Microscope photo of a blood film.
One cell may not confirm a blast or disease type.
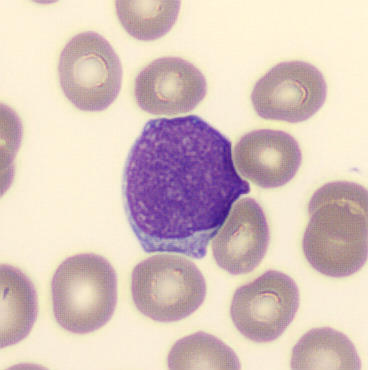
Myeloblast.